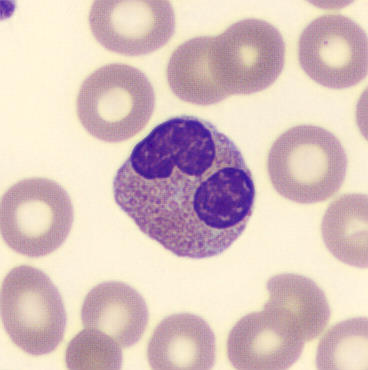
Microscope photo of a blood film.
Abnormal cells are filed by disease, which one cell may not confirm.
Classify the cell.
The cell is an eosinophil.